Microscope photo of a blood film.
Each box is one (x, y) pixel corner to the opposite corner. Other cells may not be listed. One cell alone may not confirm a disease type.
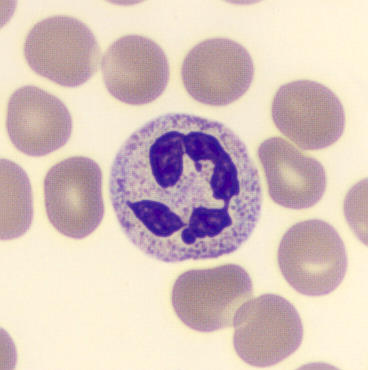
Neutrophil: (107, 109) to (264, 265)